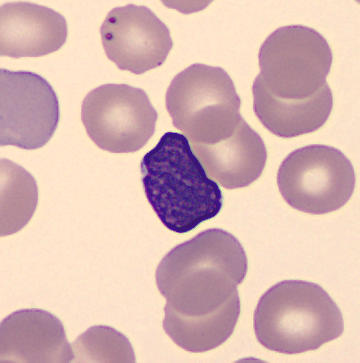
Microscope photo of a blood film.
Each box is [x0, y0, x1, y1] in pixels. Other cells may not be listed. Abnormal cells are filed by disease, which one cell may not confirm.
Follicular lymphoma cell: [139, 130, 220, 234]